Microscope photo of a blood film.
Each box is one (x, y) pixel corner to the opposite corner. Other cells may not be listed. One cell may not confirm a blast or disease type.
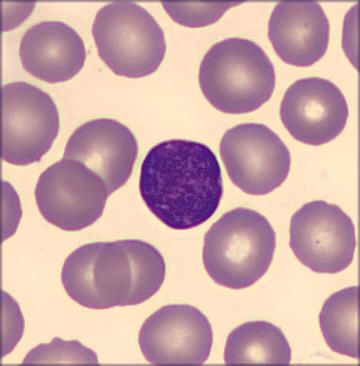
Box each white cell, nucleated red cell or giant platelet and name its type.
Follicular lymphoma cell: (138, 137) to (221, 231)